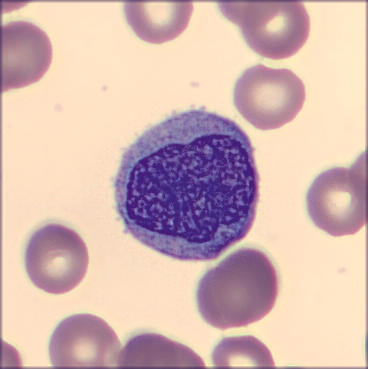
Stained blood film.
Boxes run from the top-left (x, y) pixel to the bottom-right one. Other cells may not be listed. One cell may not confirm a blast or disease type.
(112, 107) to (261, 264): monocyte